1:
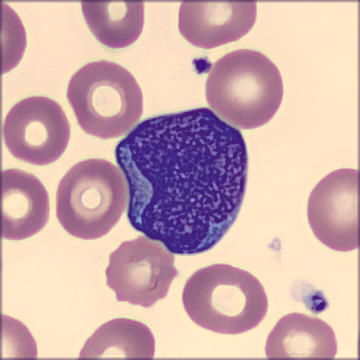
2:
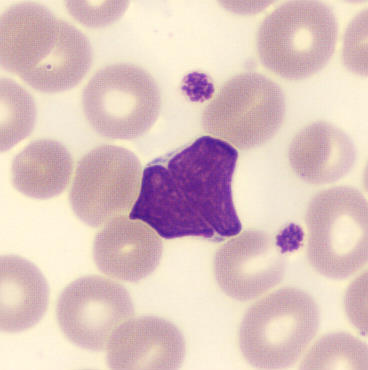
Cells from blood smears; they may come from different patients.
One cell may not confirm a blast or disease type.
1: myeloblast
2: follicular lymphoma cell